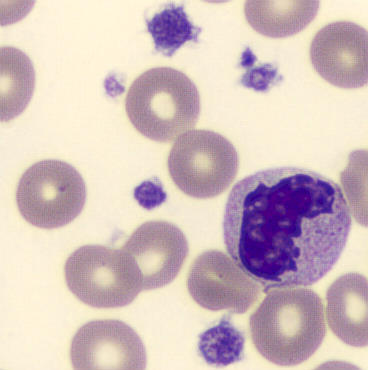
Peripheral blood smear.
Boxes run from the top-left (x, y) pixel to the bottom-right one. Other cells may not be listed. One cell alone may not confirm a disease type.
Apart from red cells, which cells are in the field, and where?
Giant platelet: (115, 2) to (195, 48)
Giant platelet: (181, 304) to (239, 367)
Neutrophil: (215, 159) to (351, 277)
3 cells are marked: giant platelet (2) and neutrophil (1).